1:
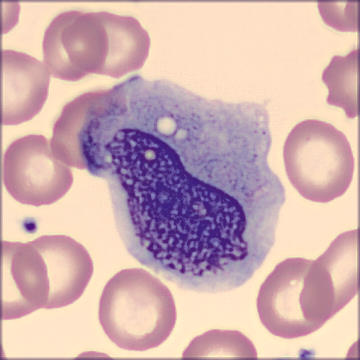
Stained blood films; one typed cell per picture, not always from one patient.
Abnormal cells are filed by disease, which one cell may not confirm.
Monocyte.
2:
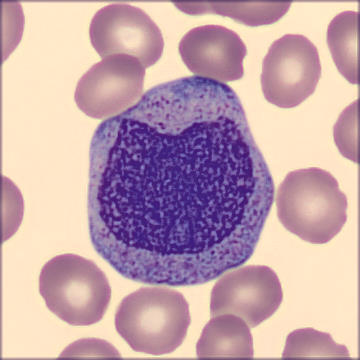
Acute promyelocytic leukemia (AML-M3) cell.